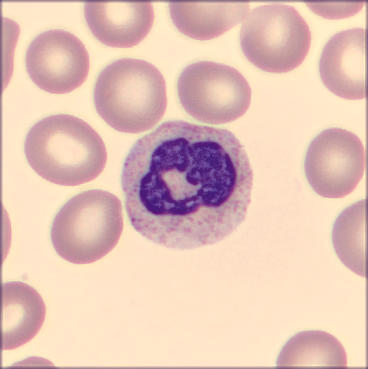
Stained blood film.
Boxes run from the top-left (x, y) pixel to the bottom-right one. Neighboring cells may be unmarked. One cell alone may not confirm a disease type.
Neutrophil: (120, 118) to (254, 252)